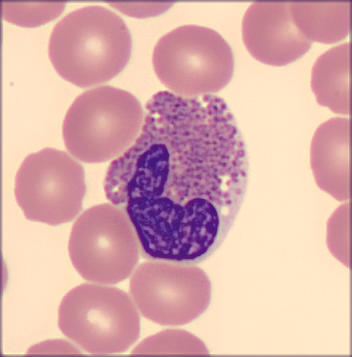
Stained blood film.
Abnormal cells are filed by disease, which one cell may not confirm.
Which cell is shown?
This is an eosinophil.